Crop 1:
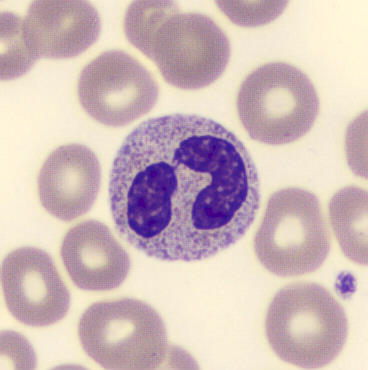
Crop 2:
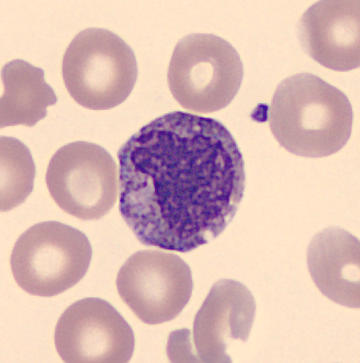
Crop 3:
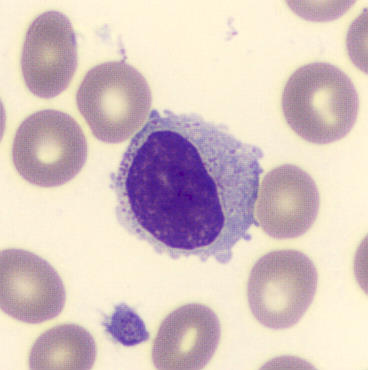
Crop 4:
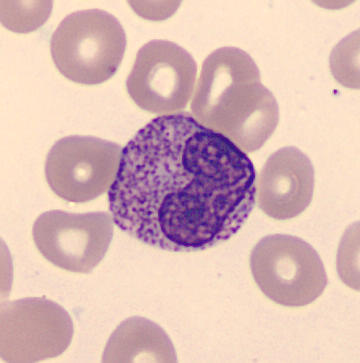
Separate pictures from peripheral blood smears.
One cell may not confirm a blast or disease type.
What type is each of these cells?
Crop 1: neutrophil
Crop 2: myelocyte
Crop 3: large granular lymphocyte
Crop 4: metamyelocyte